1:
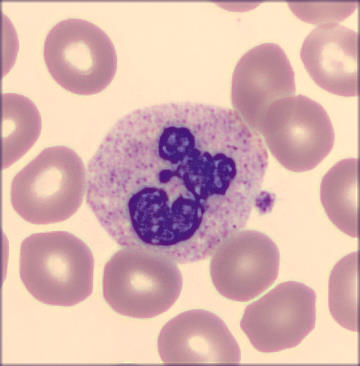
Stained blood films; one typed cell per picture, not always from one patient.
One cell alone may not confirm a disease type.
Neutrophil.
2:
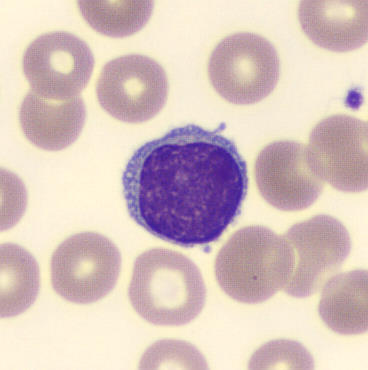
Marginal zone lymphoma cell.
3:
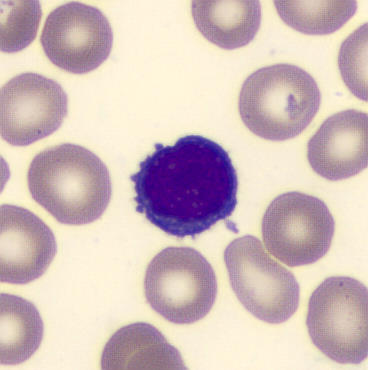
Lymphocyte.
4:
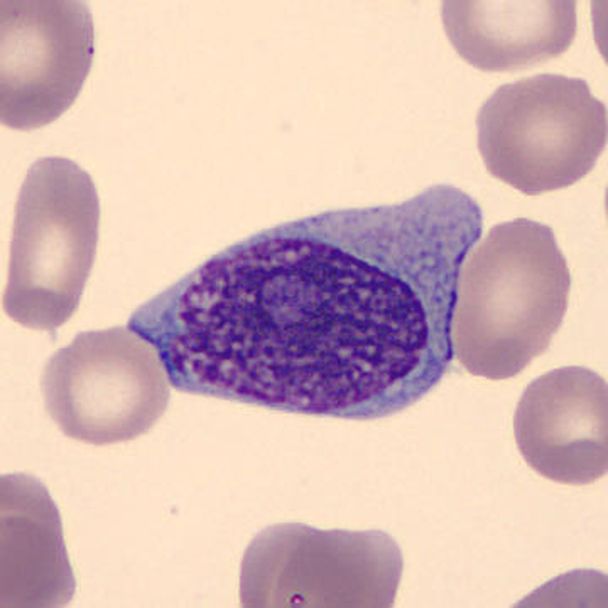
Myeloblast.
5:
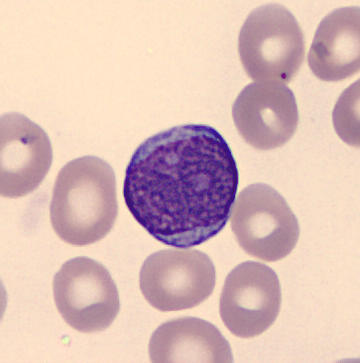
Lymphoblast.
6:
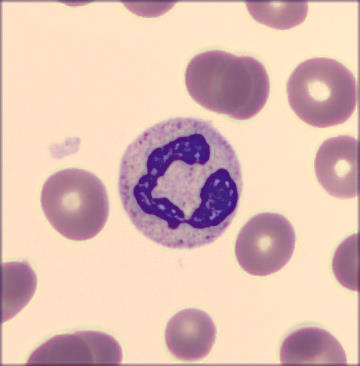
Neutrophil.
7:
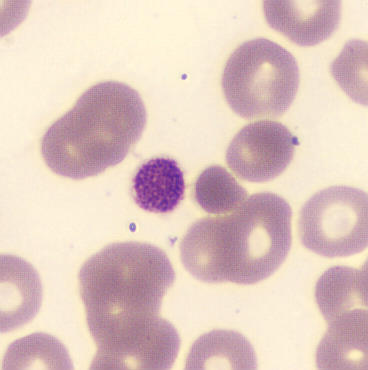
Giant platelet.
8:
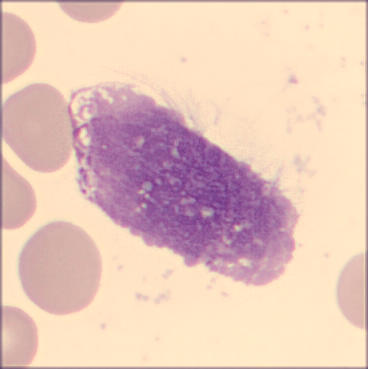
Lysed cell.